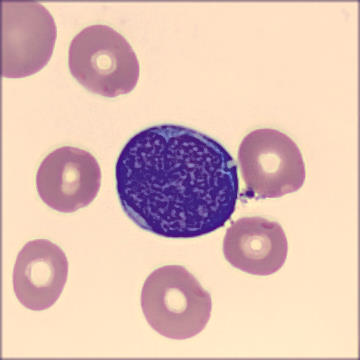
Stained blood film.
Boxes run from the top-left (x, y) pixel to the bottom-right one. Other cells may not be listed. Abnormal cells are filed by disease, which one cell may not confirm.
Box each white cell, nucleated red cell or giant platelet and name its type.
Lymphoblast: (112, 119) to (239, 242)